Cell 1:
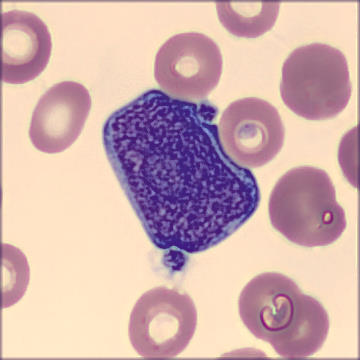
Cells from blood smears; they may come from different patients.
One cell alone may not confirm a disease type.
Undifferentiated blast.
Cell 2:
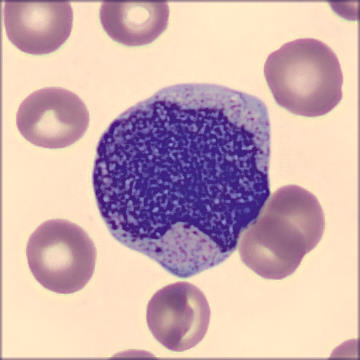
Acute promyelocytic leukemia (AML-M3) cell.
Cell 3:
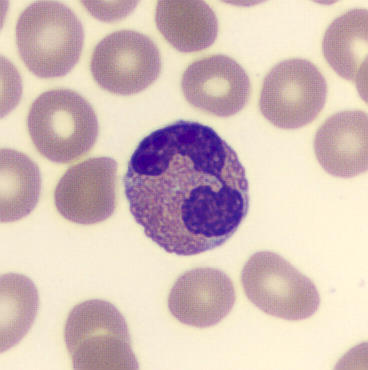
Eosinophil.
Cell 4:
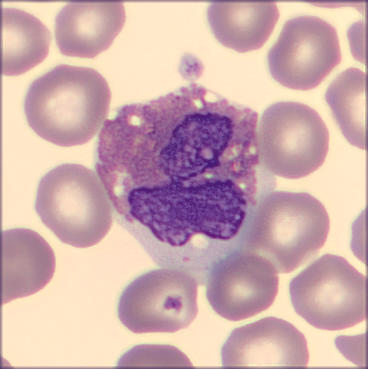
Eosinophil.
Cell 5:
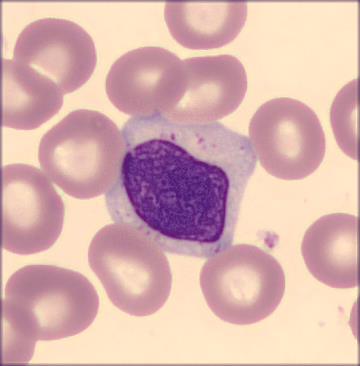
Large granular lymphocyte.
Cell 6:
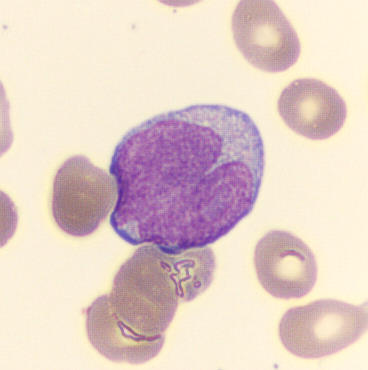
Acute promyelocytic leukemia (AML-M3) cell.
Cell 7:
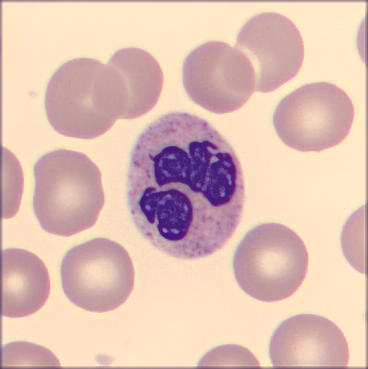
Neutrophil.
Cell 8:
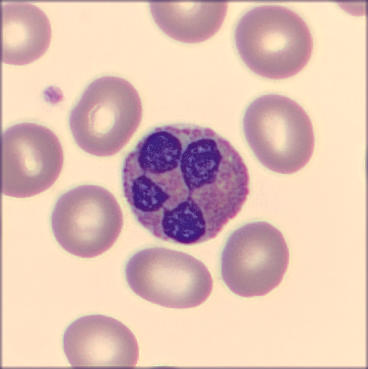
Eosinophil.